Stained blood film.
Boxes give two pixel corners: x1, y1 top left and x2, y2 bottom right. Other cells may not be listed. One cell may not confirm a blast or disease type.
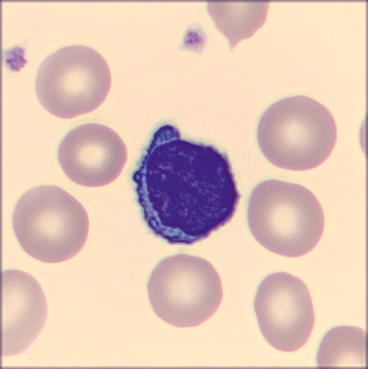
Lymphocyte: x1=130 y1=121 x2=239 y2=245